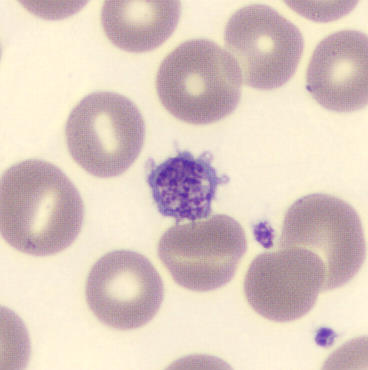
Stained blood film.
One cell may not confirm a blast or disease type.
Giant platelet.